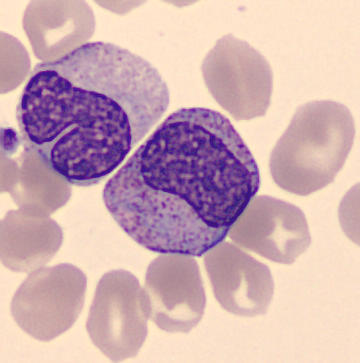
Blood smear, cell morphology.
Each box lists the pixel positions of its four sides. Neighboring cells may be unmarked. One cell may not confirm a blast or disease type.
Myelocyte: left=102, top=106, right=260, bottom=255